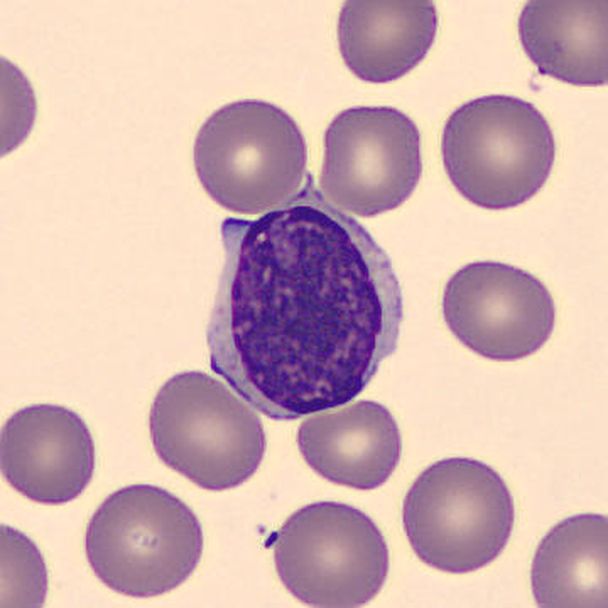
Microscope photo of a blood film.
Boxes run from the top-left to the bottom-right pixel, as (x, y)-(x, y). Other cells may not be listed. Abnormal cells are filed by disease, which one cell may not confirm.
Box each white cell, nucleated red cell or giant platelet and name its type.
Marginal zone lymphoma cell: (206, 196)-(406, 421)